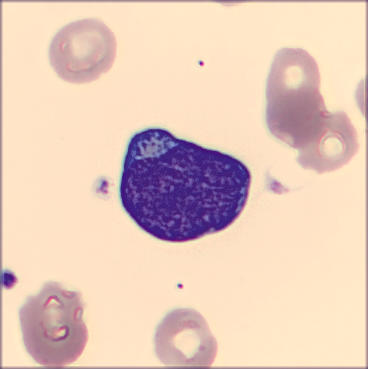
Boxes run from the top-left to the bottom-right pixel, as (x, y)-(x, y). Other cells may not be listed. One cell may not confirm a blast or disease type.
Peripheral blood smear.
(116, 123)-(251, 244): lymphoblast